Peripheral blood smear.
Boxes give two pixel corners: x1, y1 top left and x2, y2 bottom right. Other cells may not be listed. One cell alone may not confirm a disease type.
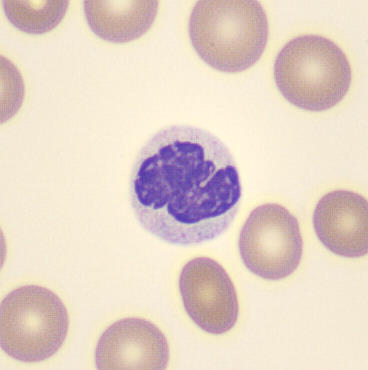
Neutrophil: x1=128 y1=121 x2=244 y2=249